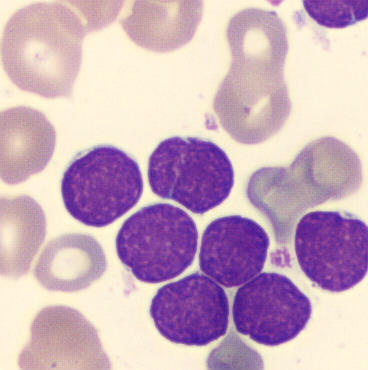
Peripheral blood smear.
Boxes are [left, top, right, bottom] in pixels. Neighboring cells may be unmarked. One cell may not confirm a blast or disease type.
7 cells are marked: follicular lymphoma cell (7).
Follicular lymphoma cell: [45, 118, 137, 234]
Follicular lymphoma cell: [100, 195, 194, 270]
Follicular lymphoma cell: [137, 270, 244, 340]
Follicular lymphoma cell: [145, 134, 236, 214]
Follicular lymphoma cell: [197, 212, 269, 286]
Follicular lymphoma cell: [231, 272, 299, 347]
Follicular lymphoma cell: [293, 208, 366, 293]